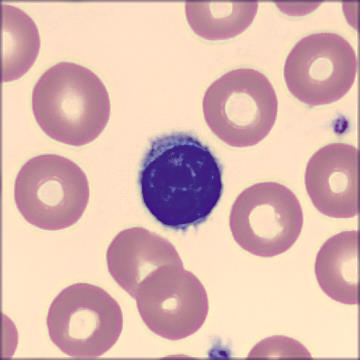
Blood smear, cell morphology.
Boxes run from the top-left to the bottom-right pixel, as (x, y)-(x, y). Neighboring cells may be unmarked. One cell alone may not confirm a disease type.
Chronic lymphocytic leukemia cell: (136, 130)-(224, 229)